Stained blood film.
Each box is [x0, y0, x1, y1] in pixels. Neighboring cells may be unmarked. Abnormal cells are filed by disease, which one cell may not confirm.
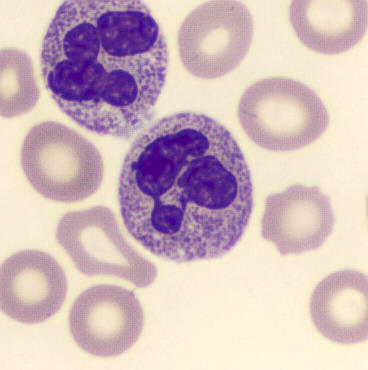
Neutrophil: [115, 109, 258, 265]